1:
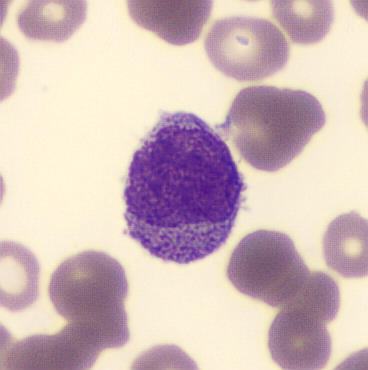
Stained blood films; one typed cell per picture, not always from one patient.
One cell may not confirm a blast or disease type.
Acute promyelocytic leukemia (AML-M3) cell.
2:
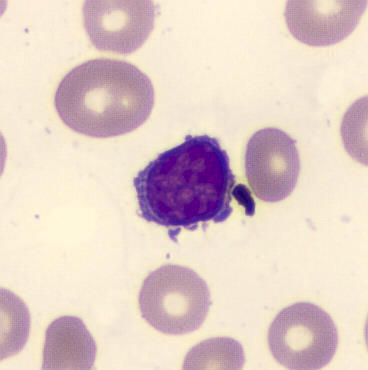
Lymphocyte.
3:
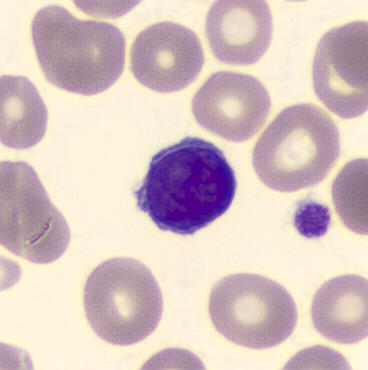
Sézary cell.
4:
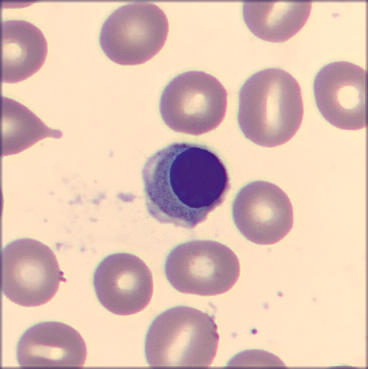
Erythroblast.
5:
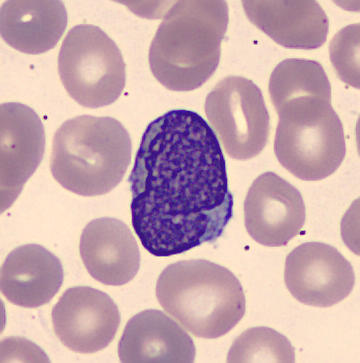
Myeloblast.
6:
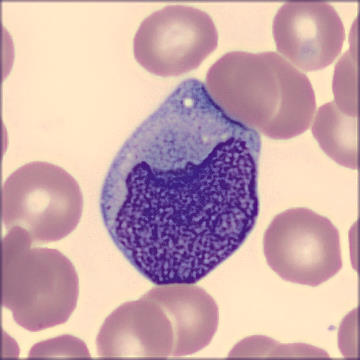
Myeloblast.
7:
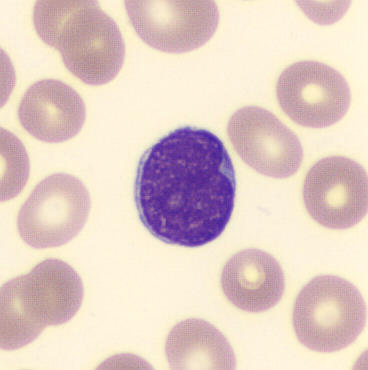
Mantle cell lymphoma cell.
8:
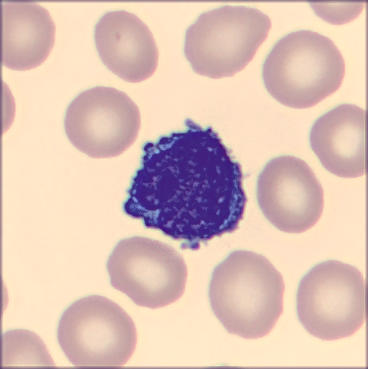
Chronic lymphocytic leukemia cell.